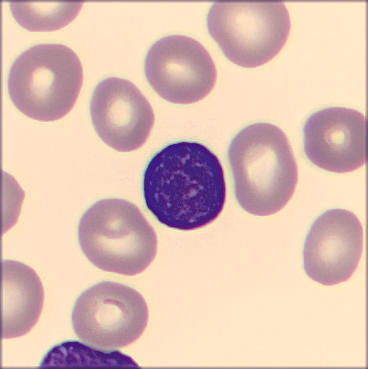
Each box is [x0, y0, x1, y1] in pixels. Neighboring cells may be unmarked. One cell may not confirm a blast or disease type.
Microscope photo of a blood film.
Lymphoblast: [141, 136, 225, 231]